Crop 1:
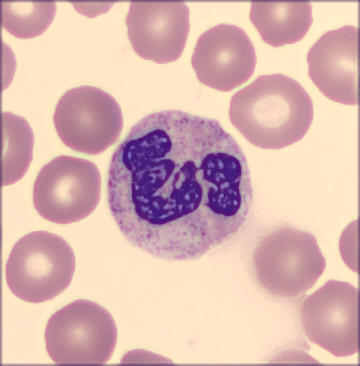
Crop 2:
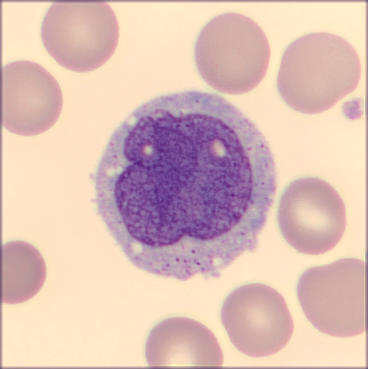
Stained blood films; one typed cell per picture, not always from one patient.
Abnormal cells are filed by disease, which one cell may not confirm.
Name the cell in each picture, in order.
Crop 1: neutrophil
Crop 2: monocyte